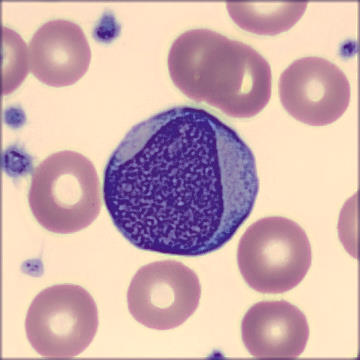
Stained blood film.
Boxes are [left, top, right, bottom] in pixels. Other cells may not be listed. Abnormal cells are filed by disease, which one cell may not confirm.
Myeloblast: [101, 104, 260, 257]